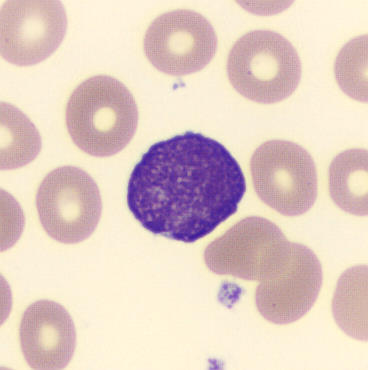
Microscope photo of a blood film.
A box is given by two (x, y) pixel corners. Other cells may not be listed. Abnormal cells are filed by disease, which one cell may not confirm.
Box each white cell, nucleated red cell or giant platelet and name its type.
Mantle cell lymphoma cell: (126, 128)-(246, 244)